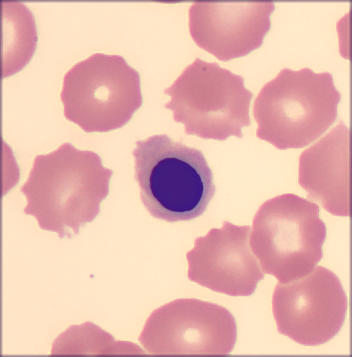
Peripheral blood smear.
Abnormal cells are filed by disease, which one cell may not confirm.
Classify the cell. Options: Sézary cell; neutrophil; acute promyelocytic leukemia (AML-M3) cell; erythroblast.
The cell is an erythroblast.